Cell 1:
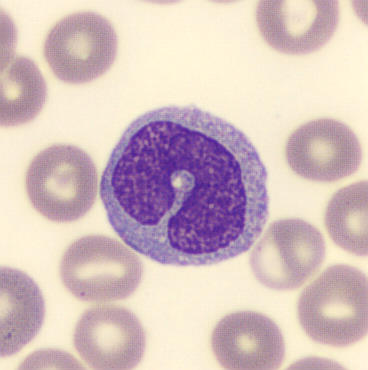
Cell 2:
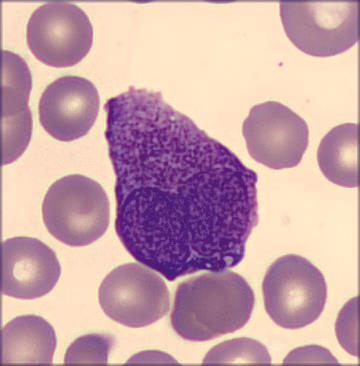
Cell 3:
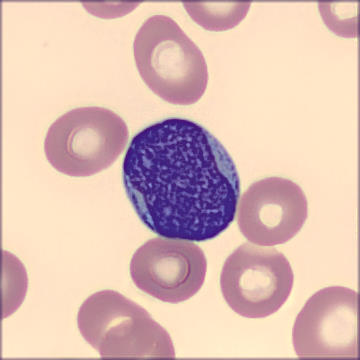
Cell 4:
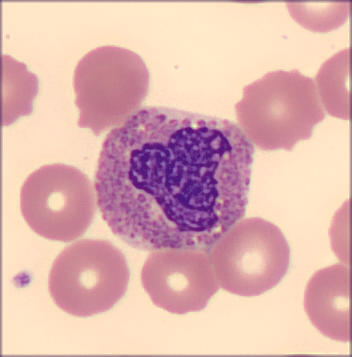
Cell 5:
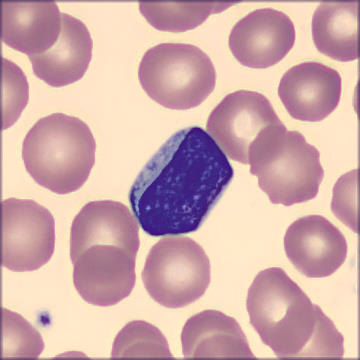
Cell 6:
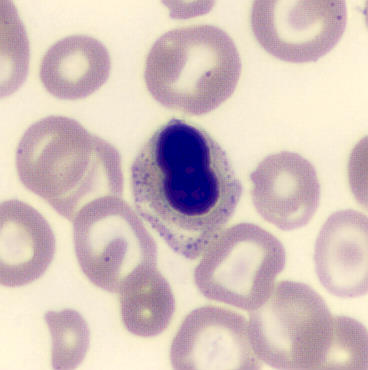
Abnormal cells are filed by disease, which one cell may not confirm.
Stained blood films; one typed cell per picture, not always from one patient.
Cell 1: monocyte
Cell 2: acute promyelocytic leukemia (AML-M3) cell
Cell 3: undifferentiated blast
Cell 4: eosinophil
Cell 5: chronic lymphocytic leukemia cell
Cell 6: erythroblast